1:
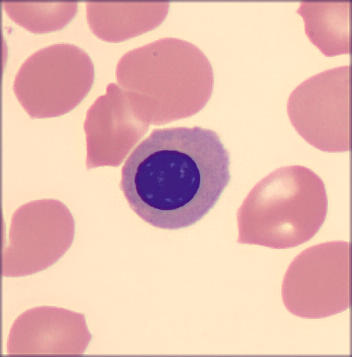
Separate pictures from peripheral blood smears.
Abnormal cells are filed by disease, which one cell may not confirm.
Erythroblast.
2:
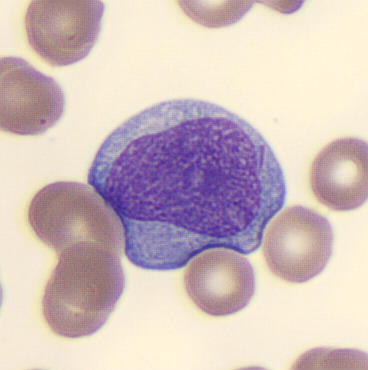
Myeloblast.
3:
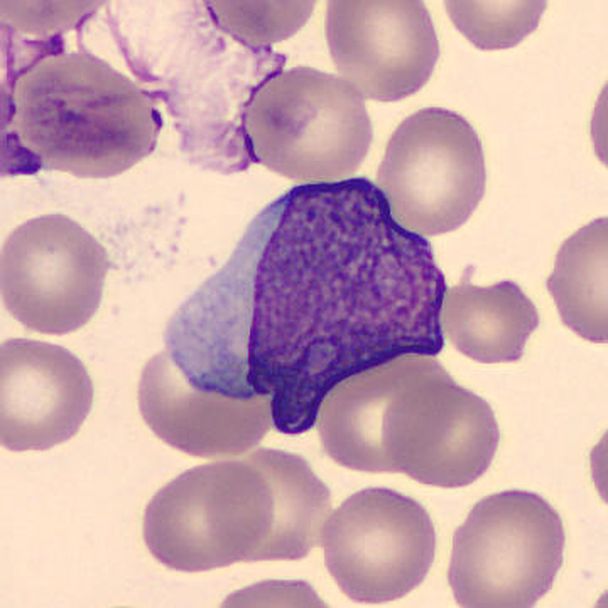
Myeloblast.
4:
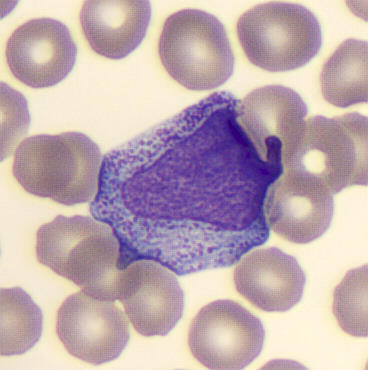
Promyelocyte.